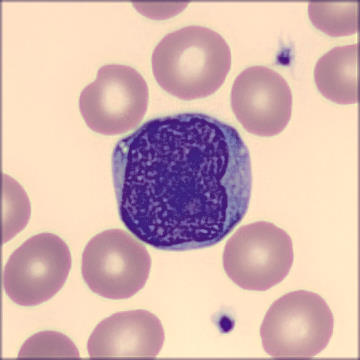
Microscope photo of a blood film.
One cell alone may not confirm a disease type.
The cell is an undifferentiated blast.